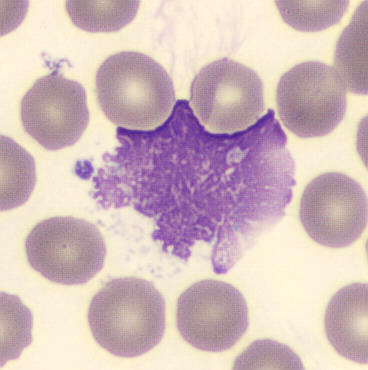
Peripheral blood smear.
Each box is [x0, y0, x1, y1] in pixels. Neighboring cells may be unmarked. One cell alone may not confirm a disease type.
[91, 99, 295, 280]: lysed cell